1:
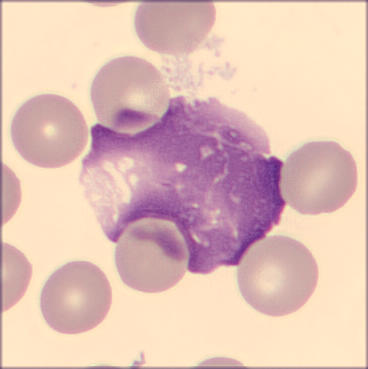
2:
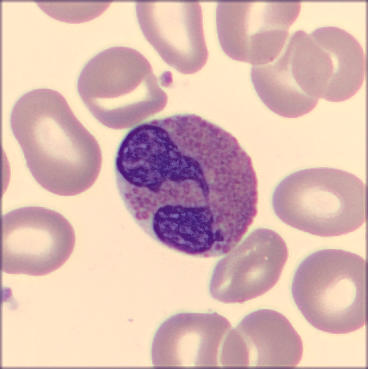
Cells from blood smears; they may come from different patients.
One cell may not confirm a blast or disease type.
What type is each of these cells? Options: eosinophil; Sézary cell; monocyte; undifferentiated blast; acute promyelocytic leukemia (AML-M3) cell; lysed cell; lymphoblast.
1: lysed cell
2: eosinophil